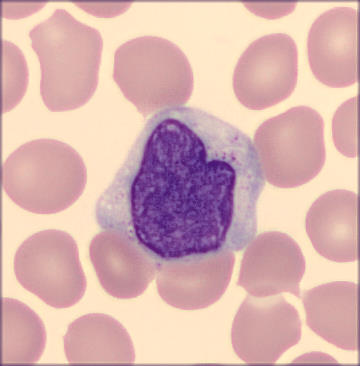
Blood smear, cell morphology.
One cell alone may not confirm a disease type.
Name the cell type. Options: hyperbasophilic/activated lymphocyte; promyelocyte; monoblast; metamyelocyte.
Hyperbasophilic/activated lymphocyte.